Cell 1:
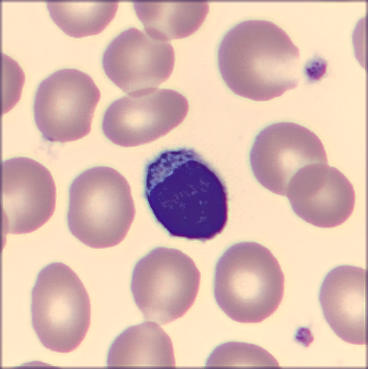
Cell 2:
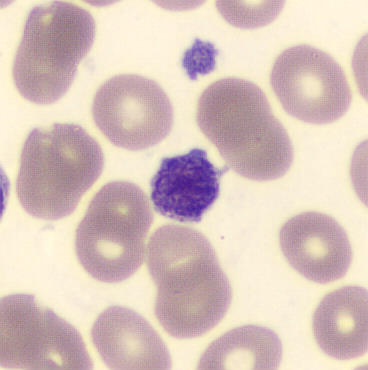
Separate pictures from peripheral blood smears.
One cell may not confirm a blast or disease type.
Cell 1: lymphocyte
Cell 2: giant platelet